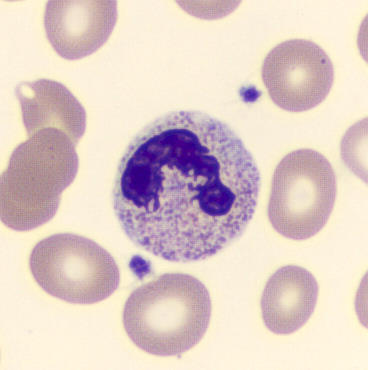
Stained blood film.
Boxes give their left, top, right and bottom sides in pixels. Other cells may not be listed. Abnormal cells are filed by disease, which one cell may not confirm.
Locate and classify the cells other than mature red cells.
Neutrophil: left=111, top=107, right=262, bottom=264